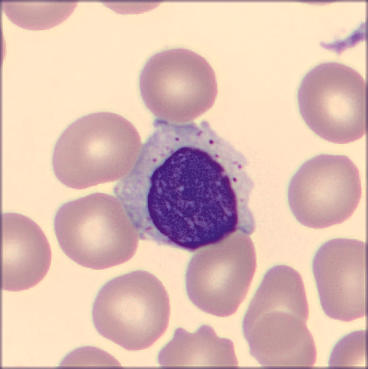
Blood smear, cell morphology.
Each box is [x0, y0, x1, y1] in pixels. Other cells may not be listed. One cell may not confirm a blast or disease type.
Large granular lymphocyte: [118, 119, 253, 252]